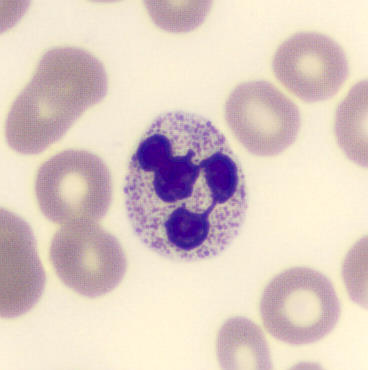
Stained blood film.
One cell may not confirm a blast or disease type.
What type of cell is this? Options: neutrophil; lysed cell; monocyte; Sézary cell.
Neutrophil.